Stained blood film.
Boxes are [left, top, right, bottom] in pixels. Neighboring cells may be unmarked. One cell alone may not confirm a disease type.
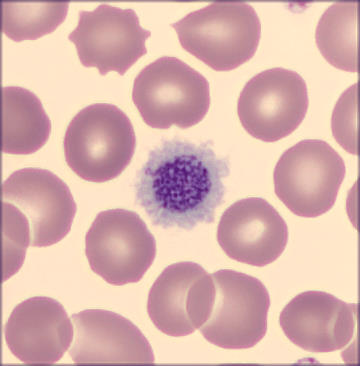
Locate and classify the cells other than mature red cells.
Giant platelet: [134, 137, 225, 230]